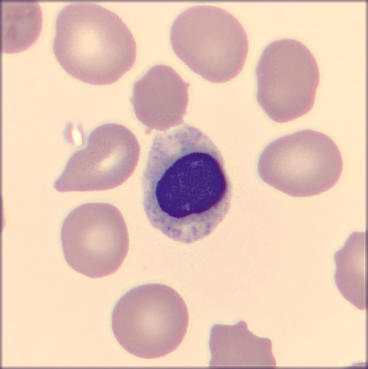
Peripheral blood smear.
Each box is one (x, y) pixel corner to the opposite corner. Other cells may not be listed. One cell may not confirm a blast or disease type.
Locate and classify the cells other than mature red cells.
Erythroblast: (142, 123) to (230, 242)